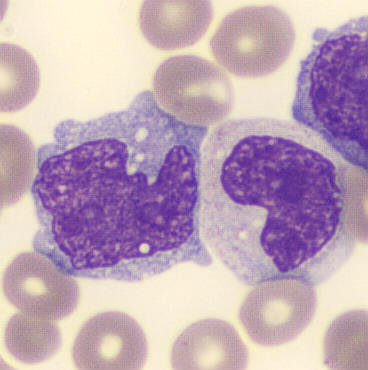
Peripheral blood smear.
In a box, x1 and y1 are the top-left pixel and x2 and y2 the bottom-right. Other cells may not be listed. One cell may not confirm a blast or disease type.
Monocyte: x1=30 y1=90 x2=213 y2=286
Monocyte: x1=202 y1=122 x2=345 y2=289